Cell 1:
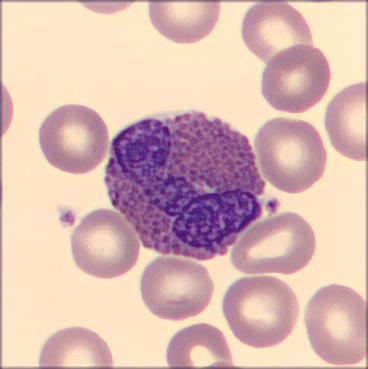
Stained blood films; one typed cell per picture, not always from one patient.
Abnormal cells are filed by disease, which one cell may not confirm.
Eosinophil.
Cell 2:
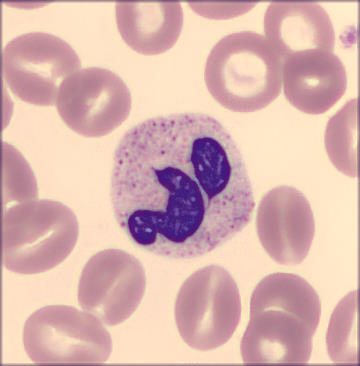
Neutrophil.
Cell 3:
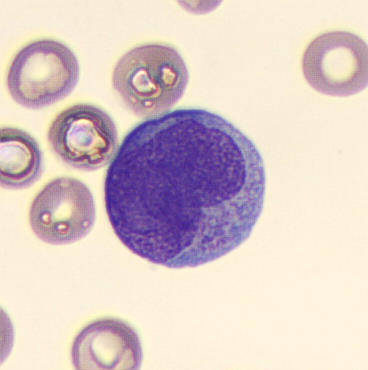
Acute promyelocytic leukemia (AML-M3) cell.
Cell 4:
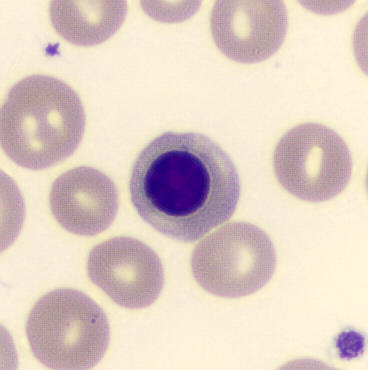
Erythroblast.